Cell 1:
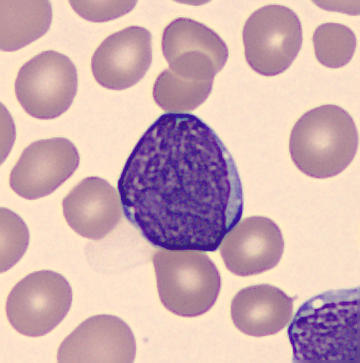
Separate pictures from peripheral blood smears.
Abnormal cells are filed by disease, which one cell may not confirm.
Lymphoblast.
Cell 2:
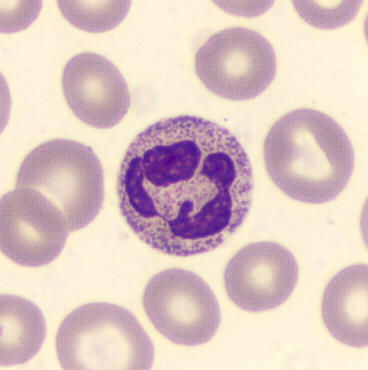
Neutrophil.
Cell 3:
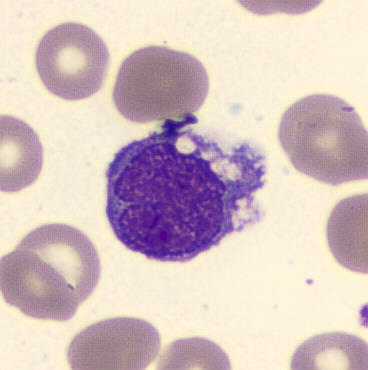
Monocyte.
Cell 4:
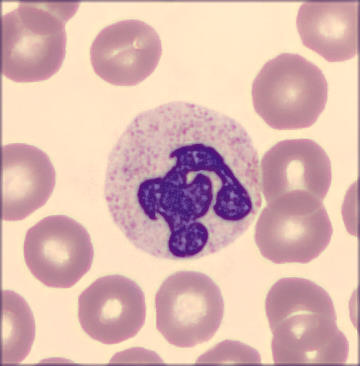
Neutrophil.
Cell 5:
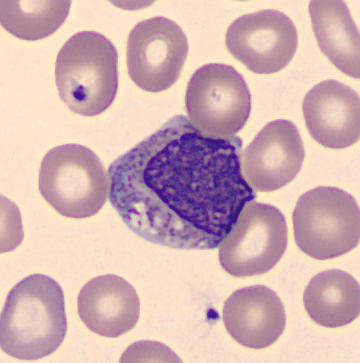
Myelocyte.
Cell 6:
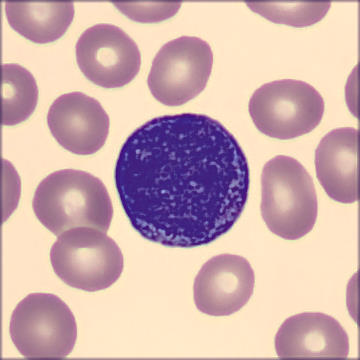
Acute promyelocytic leukemia (AML-M3) cell.